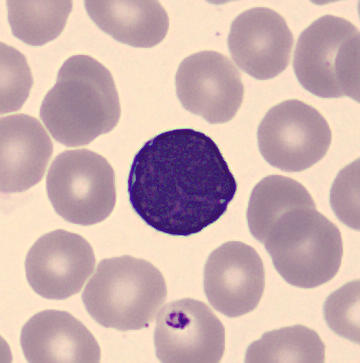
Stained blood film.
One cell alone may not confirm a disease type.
Sézary cell.